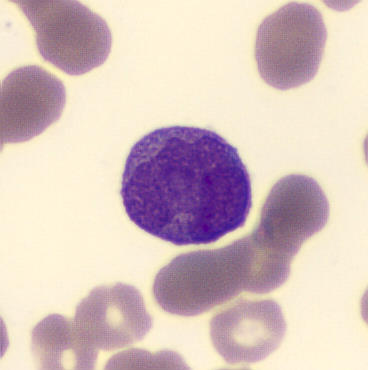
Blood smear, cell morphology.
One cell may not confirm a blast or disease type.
The cell is an acute promyelocytic leukemia (AML-M3) cell.